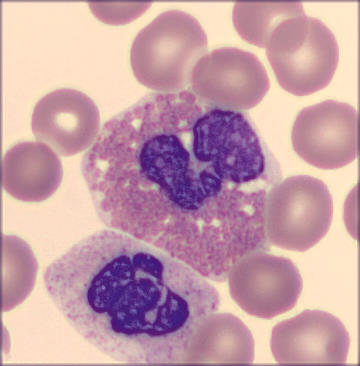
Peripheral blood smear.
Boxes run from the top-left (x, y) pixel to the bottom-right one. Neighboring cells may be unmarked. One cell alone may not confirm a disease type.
(82, 87) to (278, 284): eosinophil